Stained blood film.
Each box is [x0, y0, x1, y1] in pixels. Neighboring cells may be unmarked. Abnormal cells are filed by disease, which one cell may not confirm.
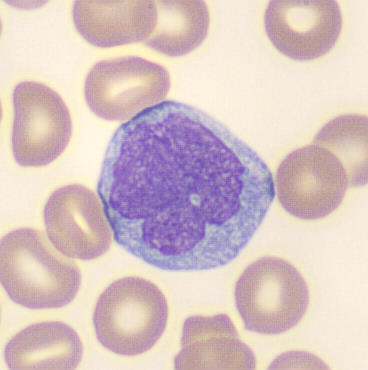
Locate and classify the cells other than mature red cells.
Monocyte: [91, 97, 279, 276]